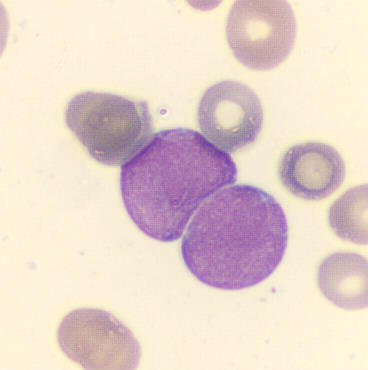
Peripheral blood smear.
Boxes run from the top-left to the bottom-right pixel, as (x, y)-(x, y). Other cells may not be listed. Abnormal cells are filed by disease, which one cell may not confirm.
Lymphoblast: (116, 120)-(236, 238)
Lymphoblast: (178, 191)-(277, 266)